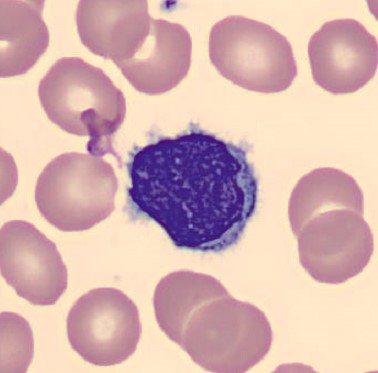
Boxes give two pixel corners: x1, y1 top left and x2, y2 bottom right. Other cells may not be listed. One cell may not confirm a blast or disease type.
Stained blood film.
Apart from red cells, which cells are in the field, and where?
Lymphocyte: x1=126 y1=123 x2=261 y2=255